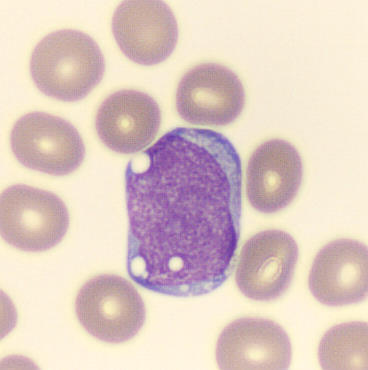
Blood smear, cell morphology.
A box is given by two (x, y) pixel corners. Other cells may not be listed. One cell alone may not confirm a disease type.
Undifferentiated blast: (120, 126)-(246, 298)